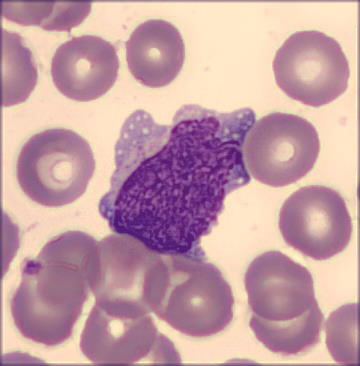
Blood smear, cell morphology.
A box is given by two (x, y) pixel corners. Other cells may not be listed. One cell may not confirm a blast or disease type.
(97, 103)-(256, 258): hyperbasophilic/activated lymphocyte